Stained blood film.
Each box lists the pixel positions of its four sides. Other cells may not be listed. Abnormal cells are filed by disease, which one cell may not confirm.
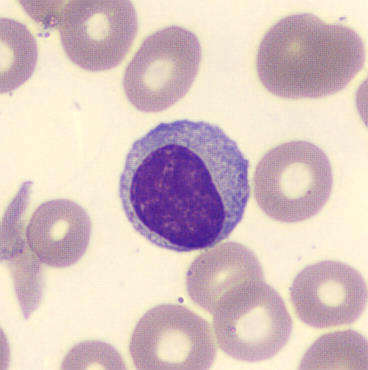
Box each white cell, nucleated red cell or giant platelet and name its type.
Lymphocyte: left=116, top=117, right=253, bottom=254